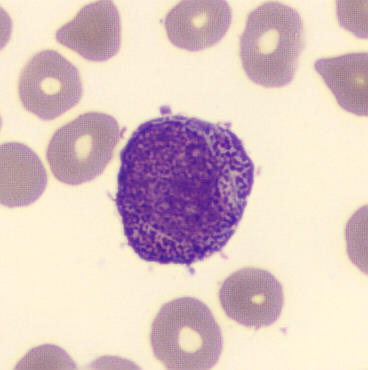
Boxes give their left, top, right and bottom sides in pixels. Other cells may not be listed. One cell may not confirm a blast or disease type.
Stained blood film.
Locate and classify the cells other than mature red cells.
Acute promyelocytic leukemia (AML-M3) cell: left=112, top=109, right=258, bottom=268